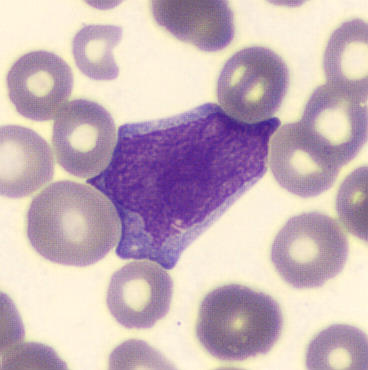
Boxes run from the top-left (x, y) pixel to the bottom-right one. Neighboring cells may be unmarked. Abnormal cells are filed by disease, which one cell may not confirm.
Stained blood film.
Monoblast: (86, 101) to (277, 272)